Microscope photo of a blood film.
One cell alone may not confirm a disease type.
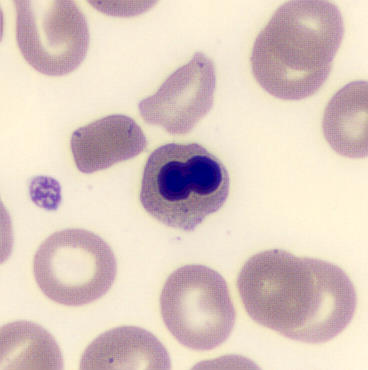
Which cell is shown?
Erythroblast.